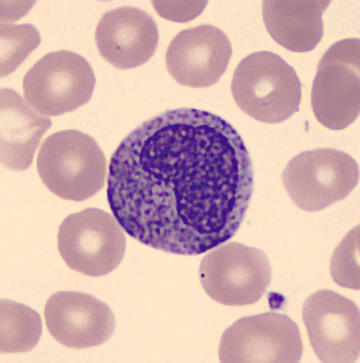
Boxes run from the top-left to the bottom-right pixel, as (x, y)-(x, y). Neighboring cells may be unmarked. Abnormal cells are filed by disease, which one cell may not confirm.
Stained blood film.
(104, 103)-(255, 255): metamyelocyte